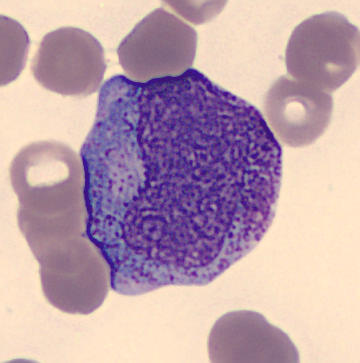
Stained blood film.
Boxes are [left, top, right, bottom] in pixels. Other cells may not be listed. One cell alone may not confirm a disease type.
Promyelocyte: [77, 61, 286, 292]